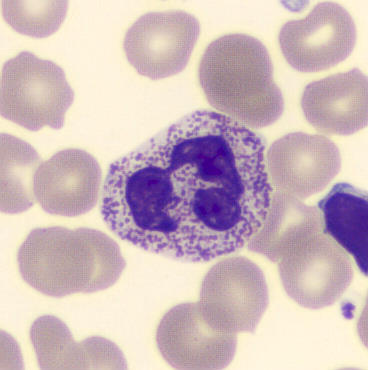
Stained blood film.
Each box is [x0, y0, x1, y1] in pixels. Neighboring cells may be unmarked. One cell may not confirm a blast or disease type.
Neutrophil: [100, 108, 274, 264]